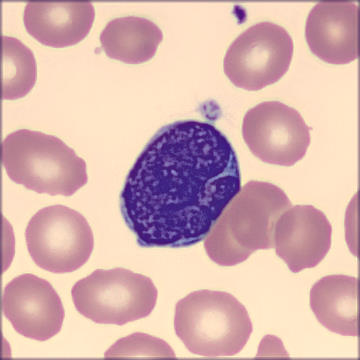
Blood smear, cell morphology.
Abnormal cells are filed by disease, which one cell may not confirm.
Undifferentiated blast.